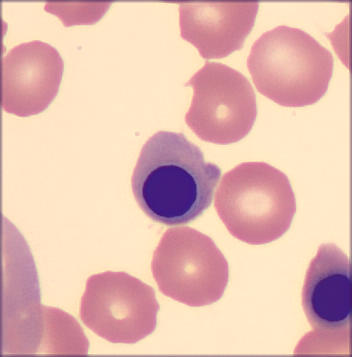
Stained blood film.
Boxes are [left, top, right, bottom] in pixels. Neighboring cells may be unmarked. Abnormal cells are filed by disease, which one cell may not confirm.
Erythroblast: [130, 131, 219, 225]